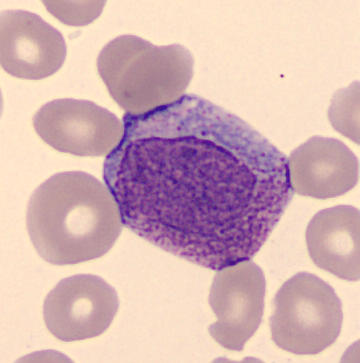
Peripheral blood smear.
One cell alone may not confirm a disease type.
Classified as a promyelocyte.